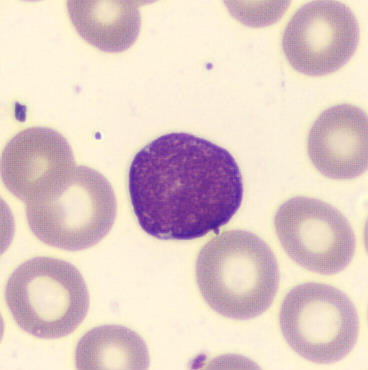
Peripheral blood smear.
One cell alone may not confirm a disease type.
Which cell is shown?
Lymphocyte.